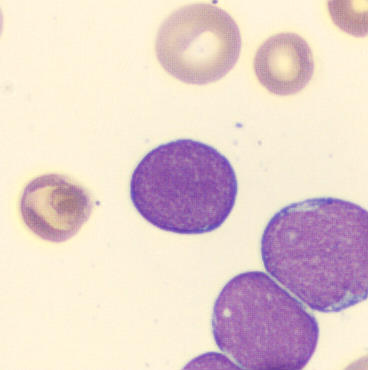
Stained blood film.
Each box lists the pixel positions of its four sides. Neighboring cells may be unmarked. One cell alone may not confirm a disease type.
left=127, top=136, right=240, bottom=237: lymphoblast
left=206, top=253, right=315, bottom=364: lymphoblast
left=259, top=192, right=368, bottom=315: lymphoblast
3 cells are marked: lymphoblast (3).